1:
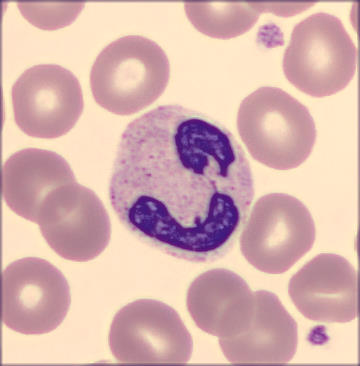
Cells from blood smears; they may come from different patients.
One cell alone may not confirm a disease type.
Neutrophil.
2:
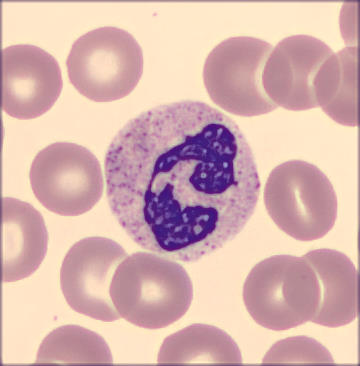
Neutrophil.
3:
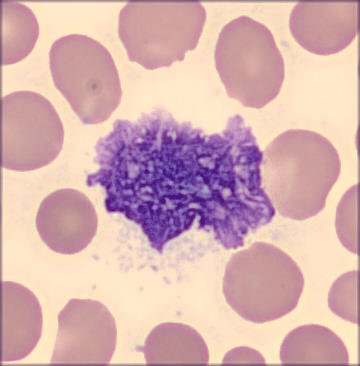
Lysed cell.